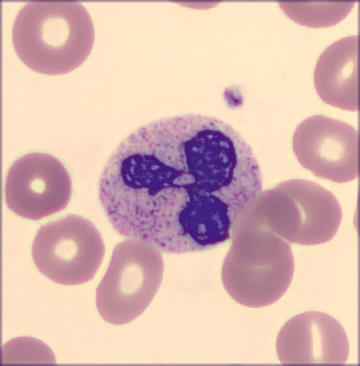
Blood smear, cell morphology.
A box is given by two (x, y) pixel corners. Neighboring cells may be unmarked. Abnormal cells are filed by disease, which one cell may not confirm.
Neutrophil: (97, 113)-(262, 256)